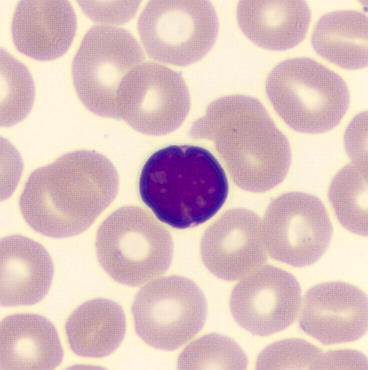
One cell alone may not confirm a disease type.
Peripheral blood smear.
The cell is a follicular lymphoma cell.